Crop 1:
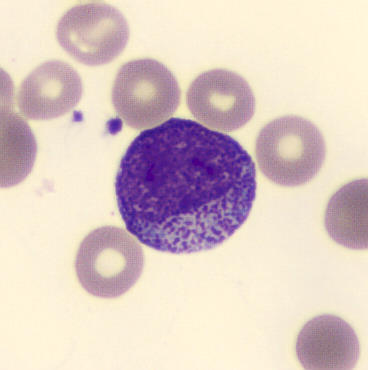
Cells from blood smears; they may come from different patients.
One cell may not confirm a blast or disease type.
Promyelocyte.
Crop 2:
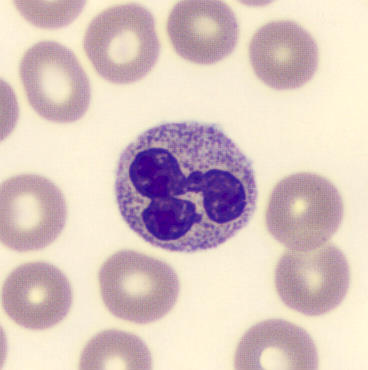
Neutrophil.
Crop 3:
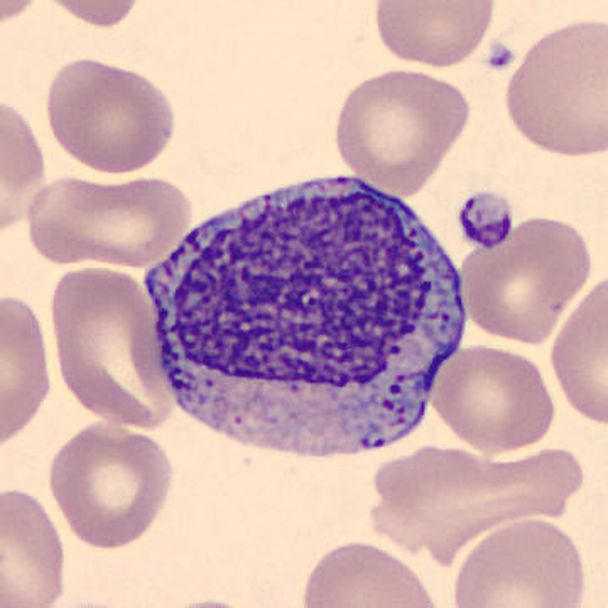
Promyelocyte.
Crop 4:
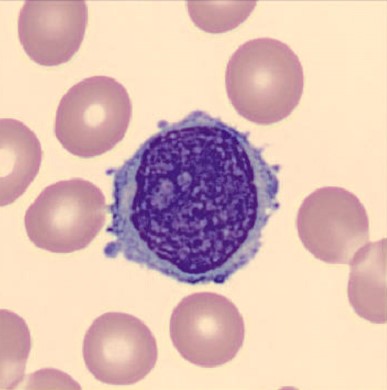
Mantle cell lymphoma cell.